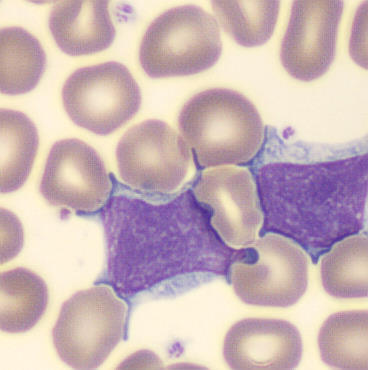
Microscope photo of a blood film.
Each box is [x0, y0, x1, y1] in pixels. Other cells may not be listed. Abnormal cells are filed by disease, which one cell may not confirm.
Hyperbasophilic/activated lymphocyte: [92, 175, 232, 303]
Hyperbasophilic/activated lymphocyte: [248, 125, 365, 257]